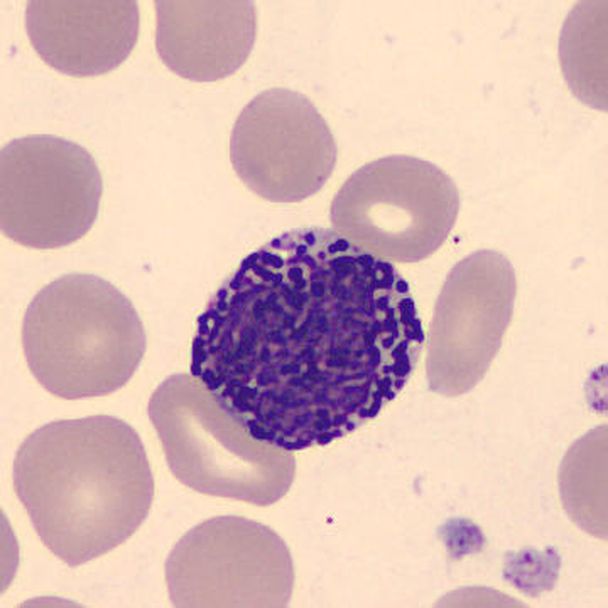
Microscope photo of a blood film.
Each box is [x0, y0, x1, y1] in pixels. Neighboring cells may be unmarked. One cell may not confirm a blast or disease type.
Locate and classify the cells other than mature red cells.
Basophil: [184, 224, 425, 456]